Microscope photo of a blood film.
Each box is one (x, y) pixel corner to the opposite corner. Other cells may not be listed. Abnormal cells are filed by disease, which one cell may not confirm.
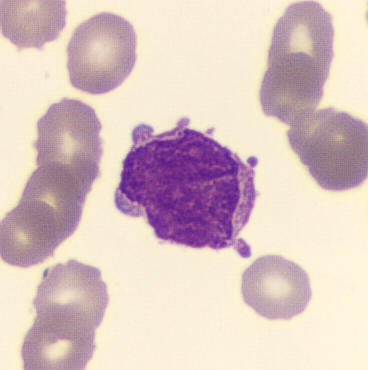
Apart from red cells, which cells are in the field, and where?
Acute promyelocytic leukemia (AML-M3) cell: (112, 119) to (260, 254)